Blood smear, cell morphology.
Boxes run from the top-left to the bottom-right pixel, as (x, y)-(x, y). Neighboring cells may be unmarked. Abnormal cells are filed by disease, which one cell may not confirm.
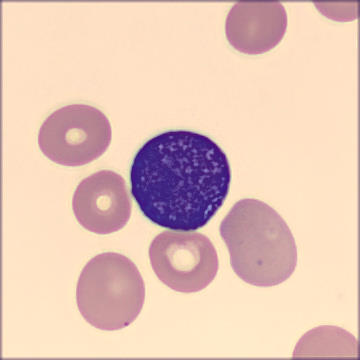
Lymphoblast: (129, 127)-(231, 231)